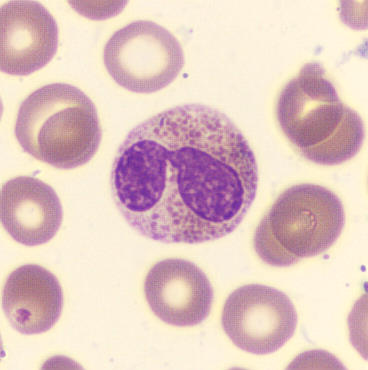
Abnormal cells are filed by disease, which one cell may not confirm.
Peripheral blood smear.
This is an eosinophil.